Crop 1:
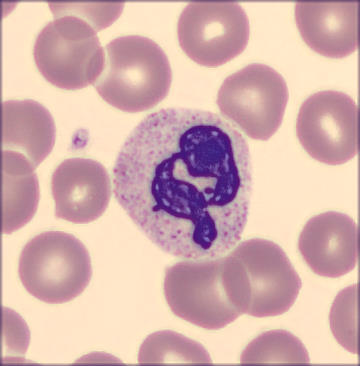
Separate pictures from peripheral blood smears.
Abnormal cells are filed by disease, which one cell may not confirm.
Neutrophil.
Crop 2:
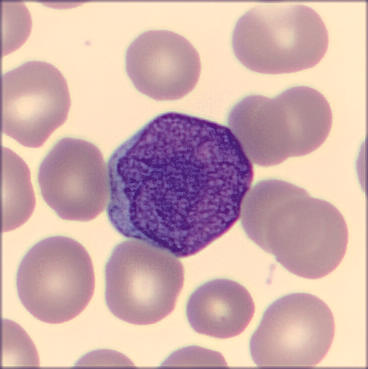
Myeloblast.